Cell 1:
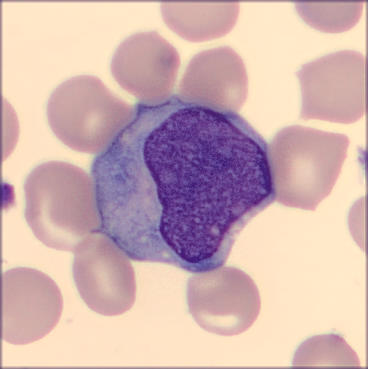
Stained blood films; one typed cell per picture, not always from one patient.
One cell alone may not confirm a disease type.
Hyperbasophilic/activated lymphocyte.
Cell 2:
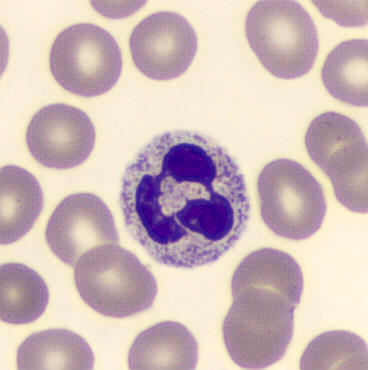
Neutrophil.
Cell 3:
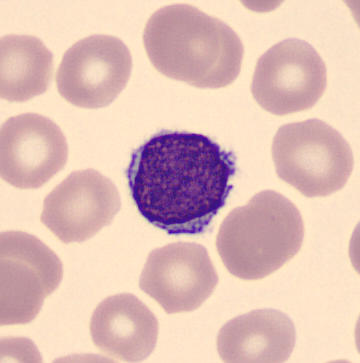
Marginal zone lymphoma cell.
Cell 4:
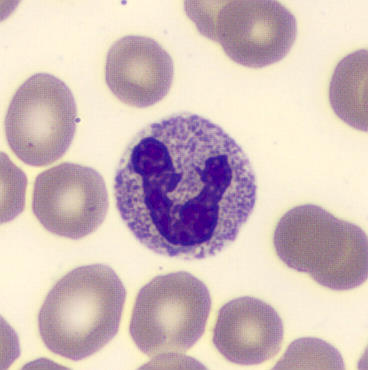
Neutrophil.
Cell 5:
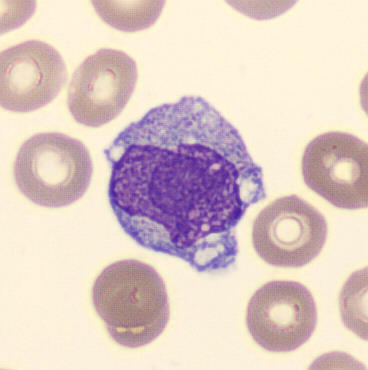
Monoblast.
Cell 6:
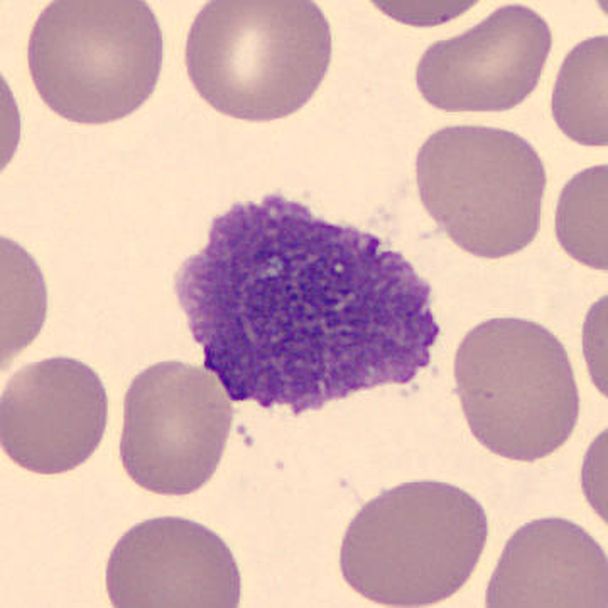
Lysed cell.